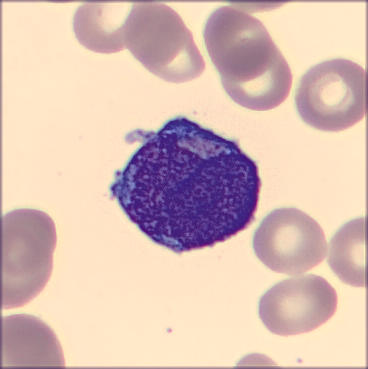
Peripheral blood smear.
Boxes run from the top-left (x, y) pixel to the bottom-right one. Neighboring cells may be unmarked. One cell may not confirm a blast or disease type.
Acute promyelocytic leukemia (AML-M3) cell: (108, 115) to (263, 256)